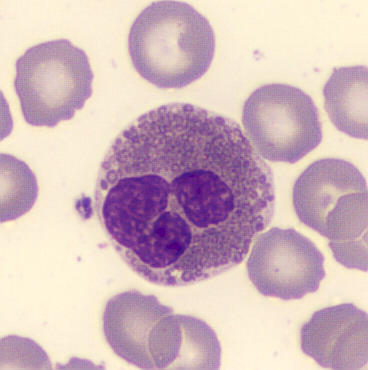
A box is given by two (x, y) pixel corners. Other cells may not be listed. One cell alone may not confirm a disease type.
Peripheral blood smear.
(92, 99)-(276, 289): eosinophil